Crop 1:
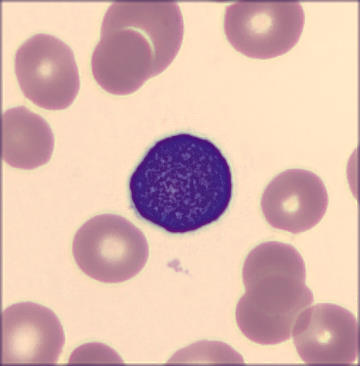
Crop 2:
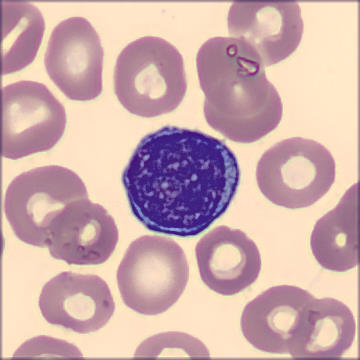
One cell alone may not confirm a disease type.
Cells from blood smears; they may come from different patients.
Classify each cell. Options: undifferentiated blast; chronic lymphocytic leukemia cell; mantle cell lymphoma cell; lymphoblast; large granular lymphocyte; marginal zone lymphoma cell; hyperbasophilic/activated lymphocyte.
Crop 1: lymphoblast
Crop 2: mantle cell lymphoma cell